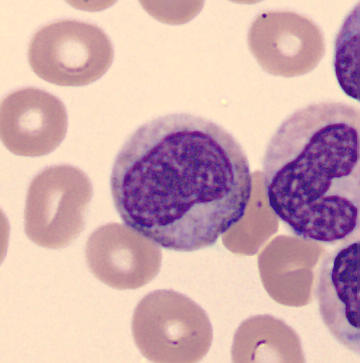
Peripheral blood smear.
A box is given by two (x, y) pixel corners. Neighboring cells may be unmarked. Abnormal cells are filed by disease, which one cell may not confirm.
(109, 112)-(255, 253): metamyelocyte